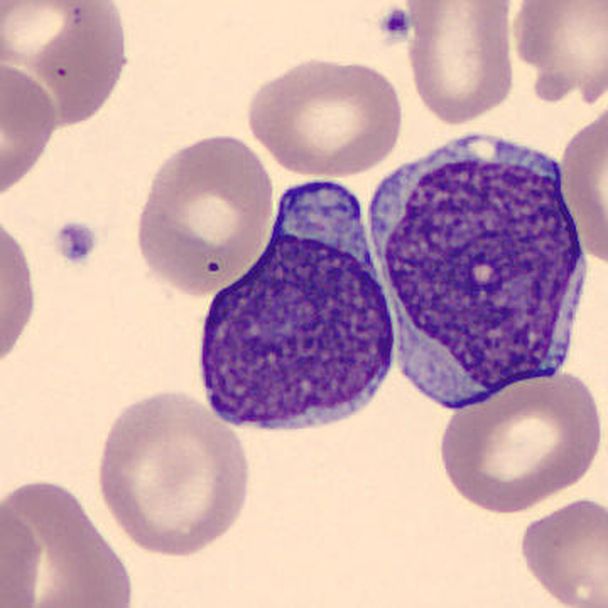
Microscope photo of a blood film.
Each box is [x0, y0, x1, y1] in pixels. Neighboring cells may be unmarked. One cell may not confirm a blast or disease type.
Myeloblast: [200, 177, 397, 434]
Myeloblast: [367, 133, 587, 409]